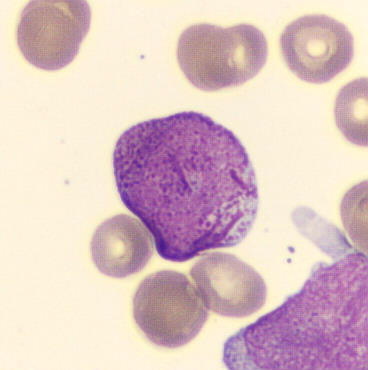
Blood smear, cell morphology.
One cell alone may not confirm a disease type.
Acute promyelocytic leukemia (AML-M3) cell.